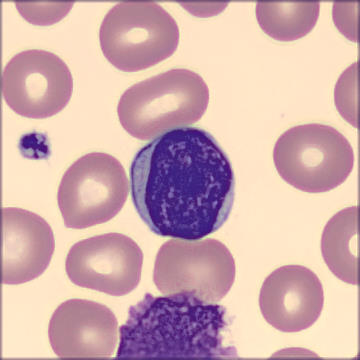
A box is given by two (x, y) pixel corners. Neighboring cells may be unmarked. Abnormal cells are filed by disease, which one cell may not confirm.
Microscope photo of a blood film.
(79, 296)-(226, 360): lysed cell
(129, 123)-(237, 241): chronic lymphocytic leukemia cell